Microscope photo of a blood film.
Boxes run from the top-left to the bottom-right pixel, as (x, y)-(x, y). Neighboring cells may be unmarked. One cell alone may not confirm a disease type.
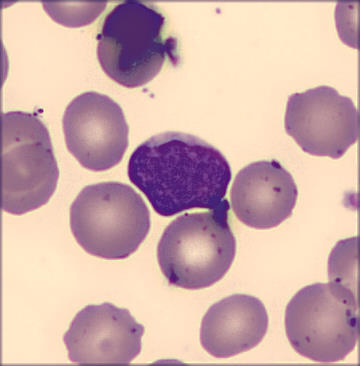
(127, 129)-(230, 217): follicular lymphoma cell